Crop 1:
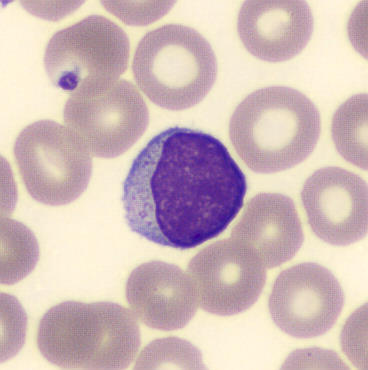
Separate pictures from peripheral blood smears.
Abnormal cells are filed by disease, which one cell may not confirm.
Lymphocyte.
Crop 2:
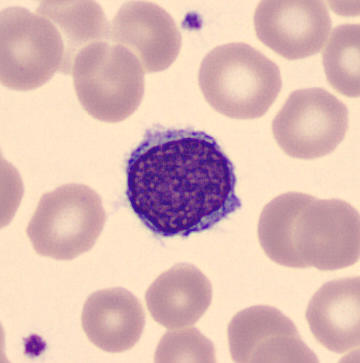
Marginal zone lymphoma cell.
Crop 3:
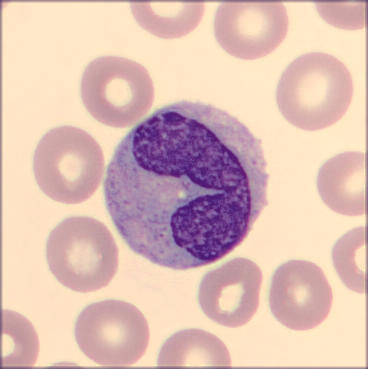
Monocyte.
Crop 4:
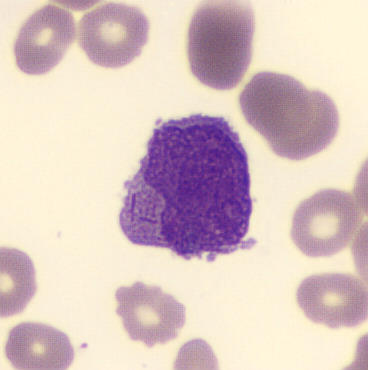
Acute promyelocytic leukemia (AML-M3) cell.